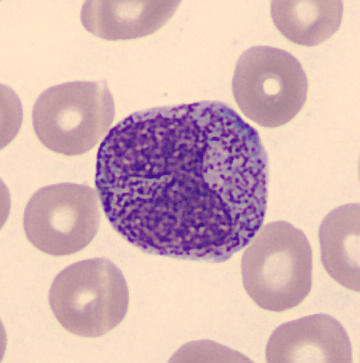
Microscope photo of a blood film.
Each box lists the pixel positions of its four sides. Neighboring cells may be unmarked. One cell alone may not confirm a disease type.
left=93, top=98, right=273, bottom=265: myelocyte